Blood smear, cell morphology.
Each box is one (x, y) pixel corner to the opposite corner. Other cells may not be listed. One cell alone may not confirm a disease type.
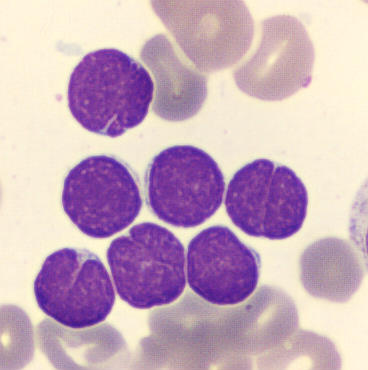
6 cells are marked: follicular lymphoma cell (6).
Follicular lymphoma cell: (32, 245) to (114, 326)
Follicular lymphoma cell: (57, 151) to (144, 238)
Follicular lymphoma cell: (65, 45) to (153, 138)
Follicular lymphoma cell: (145, 142) to (225, 228)
Follicular lymphoma cell: (170, 231) to (269, 299)
Follicular lymphoma cell: (223, 156) to (311, 239)